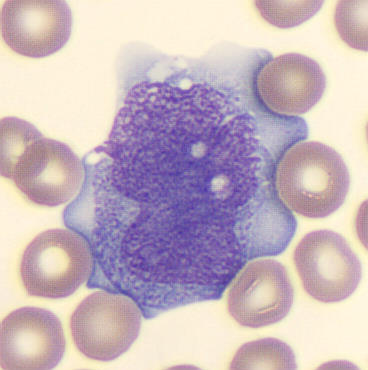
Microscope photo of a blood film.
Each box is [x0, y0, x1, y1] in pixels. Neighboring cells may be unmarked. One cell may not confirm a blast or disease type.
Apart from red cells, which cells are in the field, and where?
Monoblast: [68, 46, 309, 319]